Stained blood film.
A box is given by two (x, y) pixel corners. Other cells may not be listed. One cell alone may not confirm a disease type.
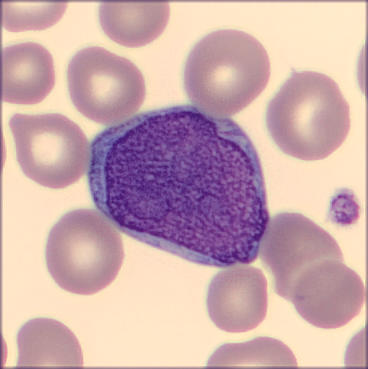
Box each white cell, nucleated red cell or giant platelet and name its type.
Myeloblast: (86, 102)-(267, 269)